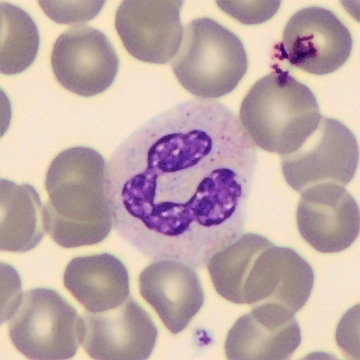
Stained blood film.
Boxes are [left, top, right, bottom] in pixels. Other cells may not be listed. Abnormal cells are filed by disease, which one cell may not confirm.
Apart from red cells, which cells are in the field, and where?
Neutrophil: [102, 99, 256, 271]